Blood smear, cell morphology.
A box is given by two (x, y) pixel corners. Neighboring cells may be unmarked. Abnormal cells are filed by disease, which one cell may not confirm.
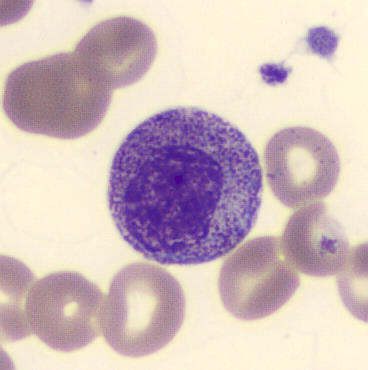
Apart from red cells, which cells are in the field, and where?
Promyelocyte: (105, 105)-(264, 267)